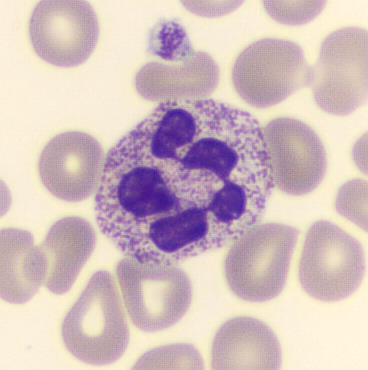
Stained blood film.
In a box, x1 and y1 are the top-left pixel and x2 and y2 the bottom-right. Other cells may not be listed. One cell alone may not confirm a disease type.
x1=91 y1=95 x2=277 y2=265: neutrophil